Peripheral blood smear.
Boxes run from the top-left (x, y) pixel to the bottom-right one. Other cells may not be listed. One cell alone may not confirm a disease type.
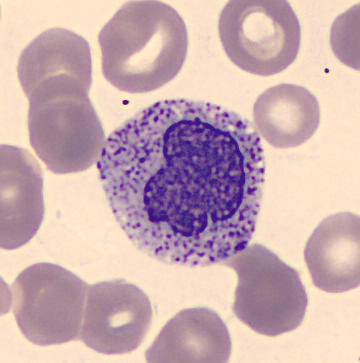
Metamyelocyte: (94, 96) to (268, 269)